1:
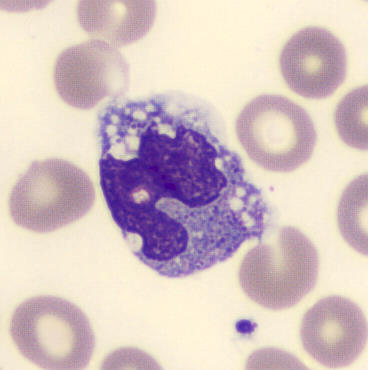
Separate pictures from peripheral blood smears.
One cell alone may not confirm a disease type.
Monocyte.
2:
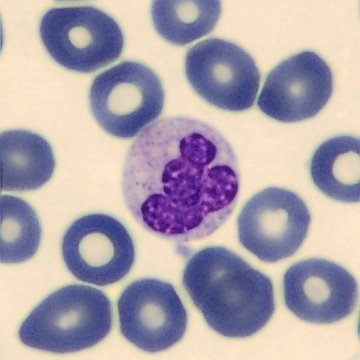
Neutrophil.
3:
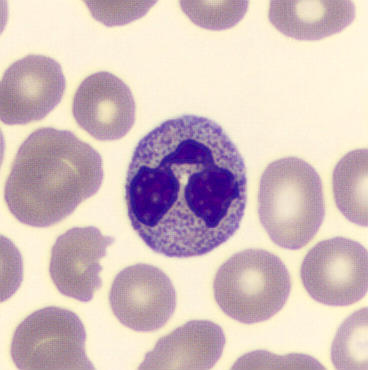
Neutrophil.
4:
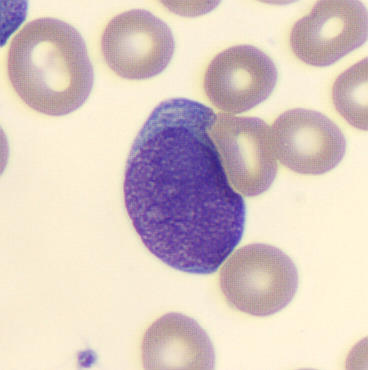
Myeloblast.